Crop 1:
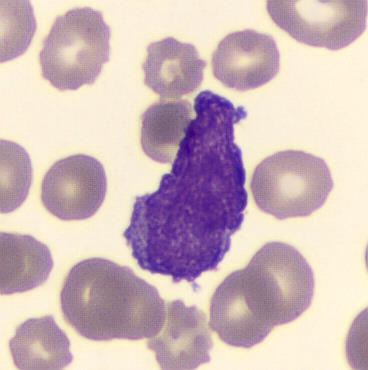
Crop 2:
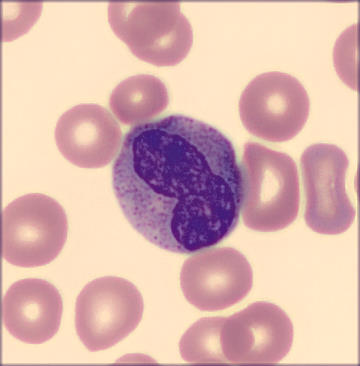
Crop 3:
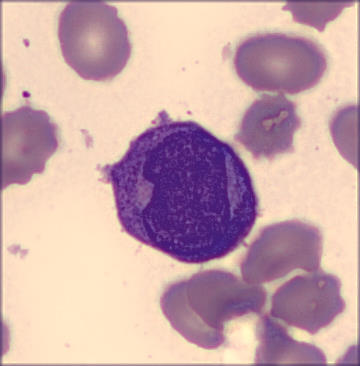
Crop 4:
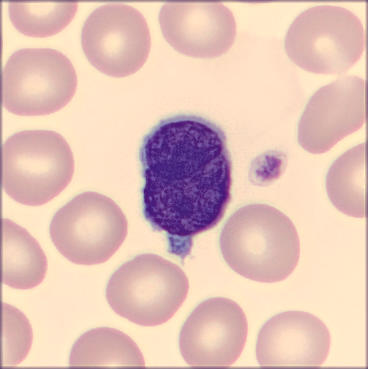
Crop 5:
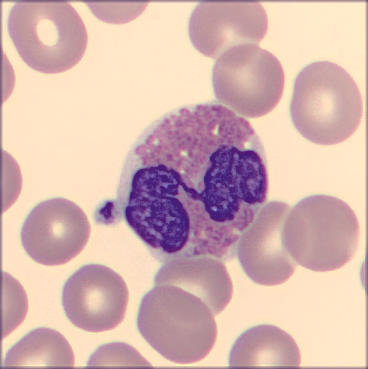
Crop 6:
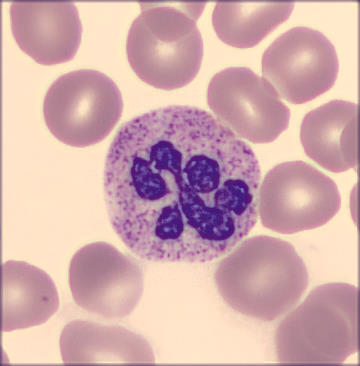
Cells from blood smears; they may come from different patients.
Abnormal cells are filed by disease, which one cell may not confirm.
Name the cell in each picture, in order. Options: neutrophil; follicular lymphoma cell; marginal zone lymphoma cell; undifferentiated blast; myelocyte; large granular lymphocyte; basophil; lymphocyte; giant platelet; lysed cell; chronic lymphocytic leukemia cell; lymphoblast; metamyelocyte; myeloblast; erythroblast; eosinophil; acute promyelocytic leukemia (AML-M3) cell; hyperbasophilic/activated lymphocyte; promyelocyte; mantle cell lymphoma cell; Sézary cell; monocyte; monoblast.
Crop 1: acute promyelocytic leukemia (AML-M3) cell
Crop 2: metamyelocyte
Crop 3: acute promyelocytic leukemia (AML-M3) cell
Crop 4: Sézary cell
Crop 5: eosinophil
Crop 6: neutrophil